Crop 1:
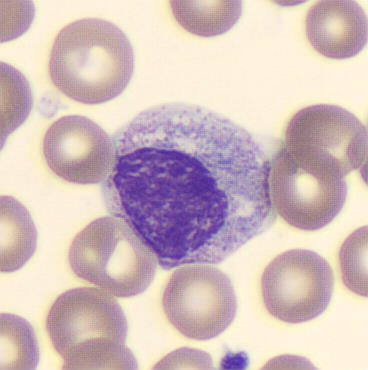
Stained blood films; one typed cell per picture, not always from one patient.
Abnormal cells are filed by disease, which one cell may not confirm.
Myelocyte.
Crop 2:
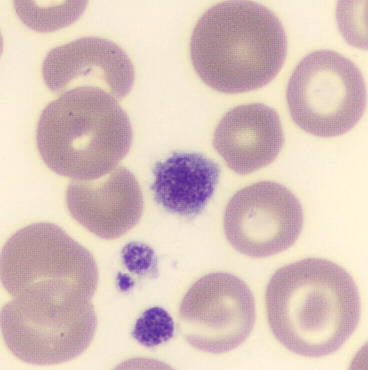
Giant platelet.
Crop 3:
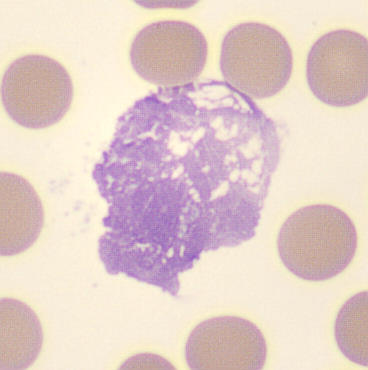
Lysed cell.